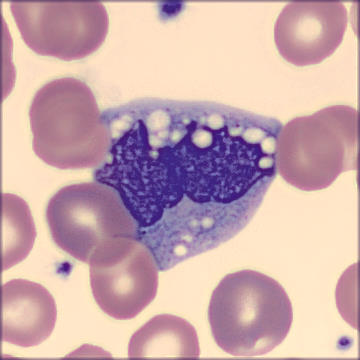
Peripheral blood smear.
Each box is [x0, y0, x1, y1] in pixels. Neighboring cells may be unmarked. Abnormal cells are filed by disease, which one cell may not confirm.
Monocyte: [93, 94, 280, 271]